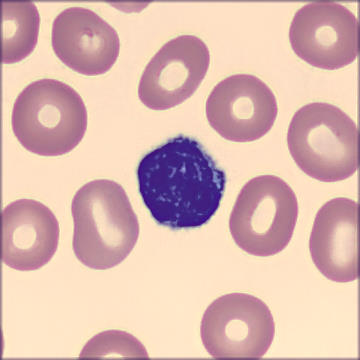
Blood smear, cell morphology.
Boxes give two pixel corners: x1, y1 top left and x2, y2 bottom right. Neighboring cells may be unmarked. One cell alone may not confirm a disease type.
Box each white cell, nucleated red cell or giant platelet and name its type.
Chronic lymphocytic leukemia cell: x1=135 y1=132 x2=226 y2=231